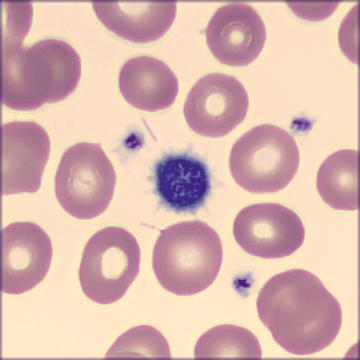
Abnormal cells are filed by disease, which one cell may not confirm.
Stained blood film.
Giant platelet.